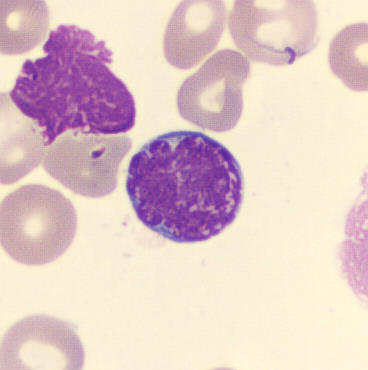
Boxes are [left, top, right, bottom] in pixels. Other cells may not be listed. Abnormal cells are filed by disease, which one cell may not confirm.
Blood smear, cell morphology.
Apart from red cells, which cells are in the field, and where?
Lysed cell: [10, 15, 165, 138]
Follicular lymphoma cell: [125, 127, 246, 247]